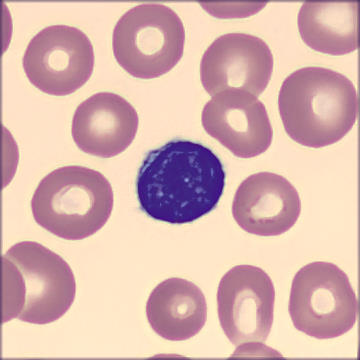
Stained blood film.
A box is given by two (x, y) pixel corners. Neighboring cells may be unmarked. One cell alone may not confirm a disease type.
(135, 135)-(227, 224): chronic lymphocytic leukemia cell